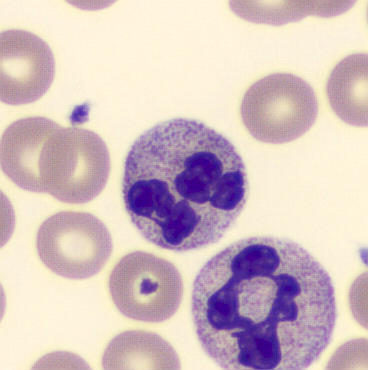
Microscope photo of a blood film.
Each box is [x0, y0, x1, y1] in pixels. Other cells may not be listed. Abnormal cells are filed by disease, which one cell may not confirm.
Neutrophil: [119, 114, 252, 254]
Neutrophil: [188, 233, 338, 370]